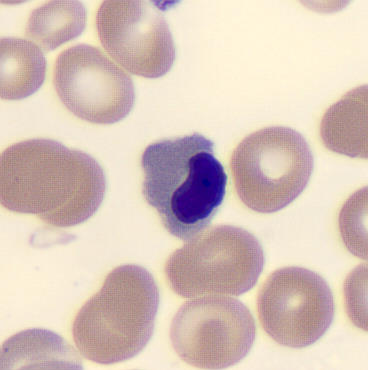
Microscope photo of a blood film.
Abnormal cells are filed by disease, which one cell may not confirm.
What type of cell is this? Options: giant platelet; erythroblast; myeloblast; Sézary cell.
The cell is an erythroblast.